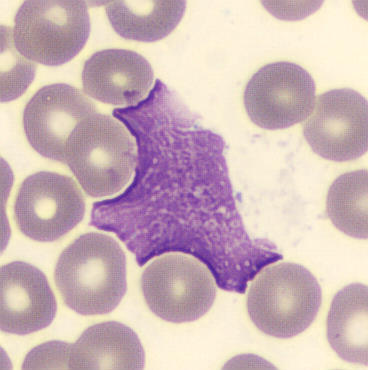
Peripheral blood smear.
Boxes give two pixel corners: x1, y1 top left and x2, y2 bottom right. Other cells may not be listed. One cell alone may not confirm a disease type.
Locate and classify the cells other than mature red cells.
Lysed cell: x1=88 y1=79 x2=274 y2=294